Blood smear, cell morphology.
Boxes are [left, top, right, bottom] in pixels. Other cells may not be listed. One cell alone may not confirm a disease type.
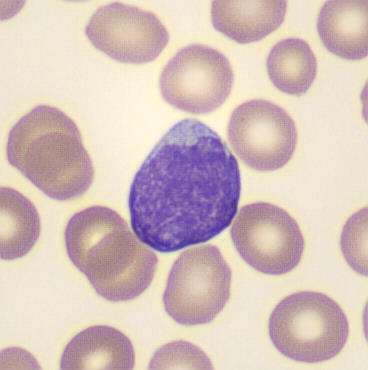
Undifferentiated blast: [122, 114, 245, 260]